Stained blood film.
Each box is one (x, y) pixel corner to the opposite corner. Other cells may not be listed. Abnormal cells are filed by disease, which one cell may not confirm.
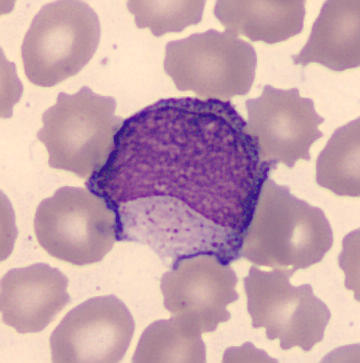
(86, 93) to (268, 266): myelocyte